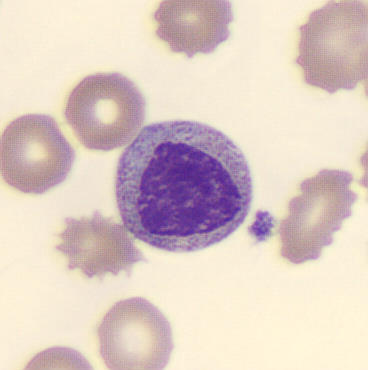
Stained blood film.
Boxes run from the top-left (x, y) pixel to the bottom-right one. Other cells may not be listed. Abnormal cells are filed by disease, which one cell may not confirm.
(111, 118) to (255, 255): myelocyte